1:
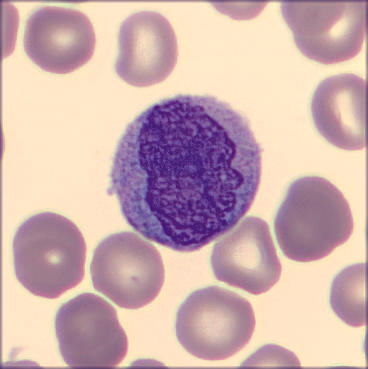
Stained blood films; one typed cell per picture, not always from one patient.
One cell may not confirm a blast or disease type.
Monocyte.
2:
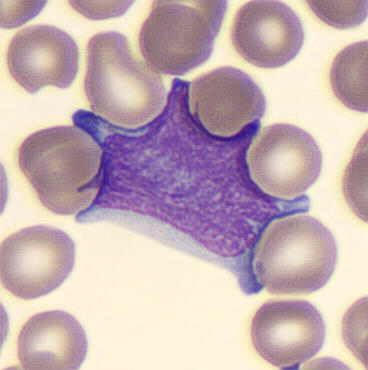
Myeloblast.
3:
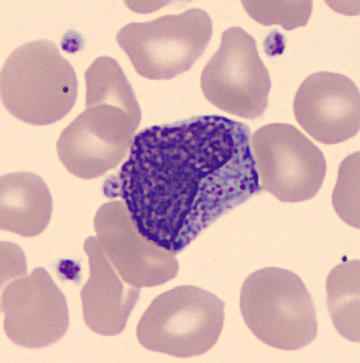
Myelocyte.